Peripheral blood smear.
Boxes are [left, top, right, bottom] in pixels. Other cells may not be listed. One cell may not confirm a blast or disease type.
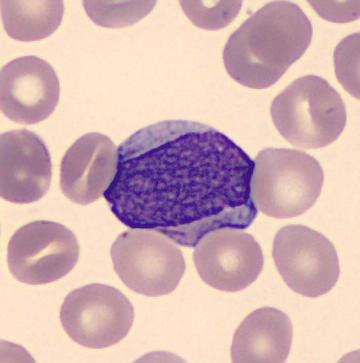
[101, 116, 258, 250]: myeloblast